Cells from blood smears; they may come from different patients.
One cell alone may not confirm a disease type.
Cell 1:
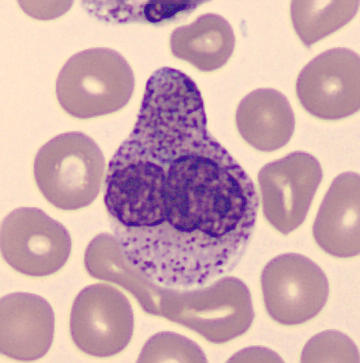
Metamyelocyte.
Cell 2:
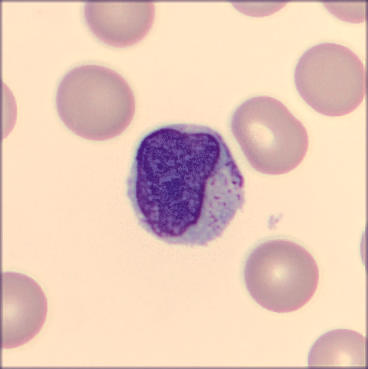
Large granular lymphocyte.